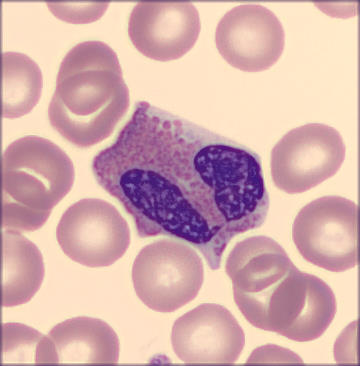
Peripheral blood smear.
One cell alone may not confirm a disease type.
This is an eosinophil.